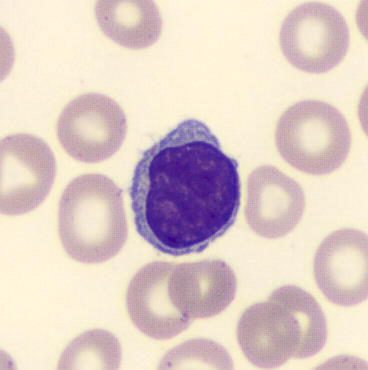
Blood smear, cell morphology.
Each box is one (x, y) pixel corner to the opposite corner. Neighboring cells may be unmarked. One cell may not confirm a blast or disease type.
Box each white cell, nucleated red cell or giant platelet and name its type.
Lymphocyte: (128, 118) to (243, 258)